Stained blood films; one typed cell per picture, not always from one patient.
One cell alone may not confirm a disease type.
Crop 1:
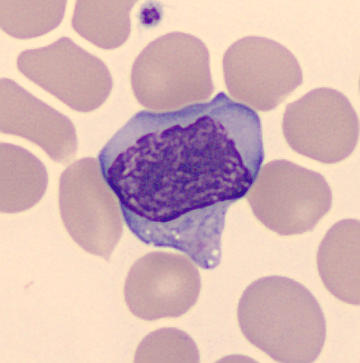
Hyperbasophilic/activated lymphocyte.
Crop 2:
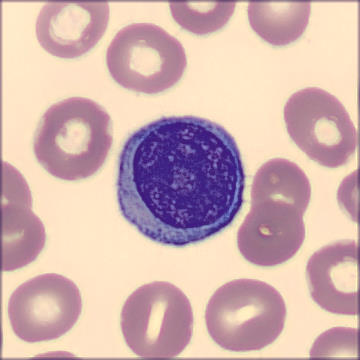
Mantle cell lymphoma cell.
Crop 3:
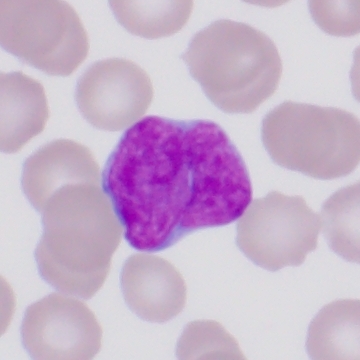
Follicular lymphoma cell.